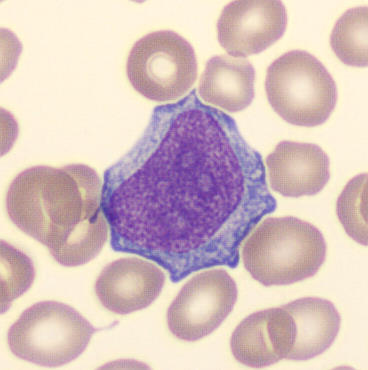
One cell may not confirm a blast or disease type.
Stained blood film.
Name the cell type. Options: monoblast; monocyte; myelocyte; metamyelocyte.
The cell is a monoblast.